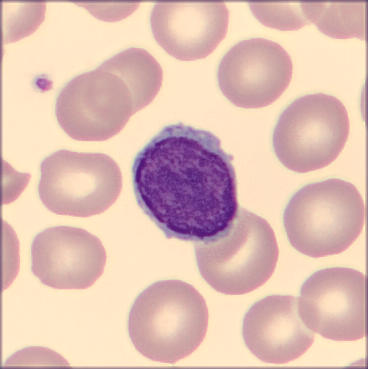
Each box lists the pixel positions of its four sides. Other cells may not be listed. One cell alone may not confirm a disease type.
Stained blood film.
Lymphocyte: left=130, top=121, right=238, bottom=243